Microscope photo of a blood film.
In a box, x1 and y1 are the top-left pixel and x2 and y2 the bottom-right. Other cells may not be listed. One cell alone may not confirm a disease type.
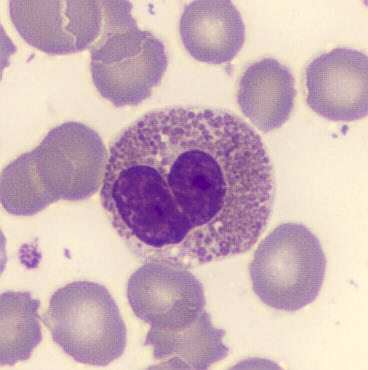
Eosinophil: x1=98 y1=103 x2=278 y2=269